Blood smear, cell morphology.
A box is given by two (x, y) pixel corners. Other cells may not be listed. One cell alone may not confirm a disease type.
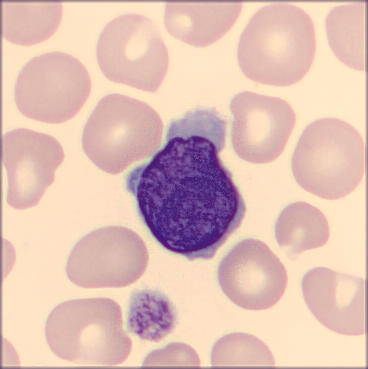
(127, 109)-(246, 260): Sézary cell